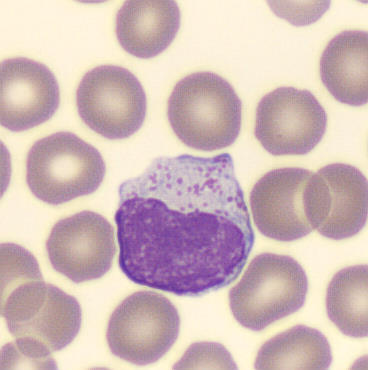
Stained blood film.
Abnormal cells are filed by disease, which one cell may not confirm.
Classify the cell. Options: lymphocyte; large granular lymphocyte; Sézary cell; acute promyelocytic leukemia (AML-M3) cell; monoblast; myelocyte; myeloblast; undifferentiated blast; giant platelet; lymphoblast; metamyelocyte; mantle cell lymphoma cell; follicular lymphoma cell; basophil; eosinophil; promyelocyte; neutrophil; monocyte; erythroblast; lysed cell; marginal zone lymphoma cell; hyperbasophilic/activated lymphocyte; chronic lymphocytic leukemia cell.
Large granular lymphocyte.